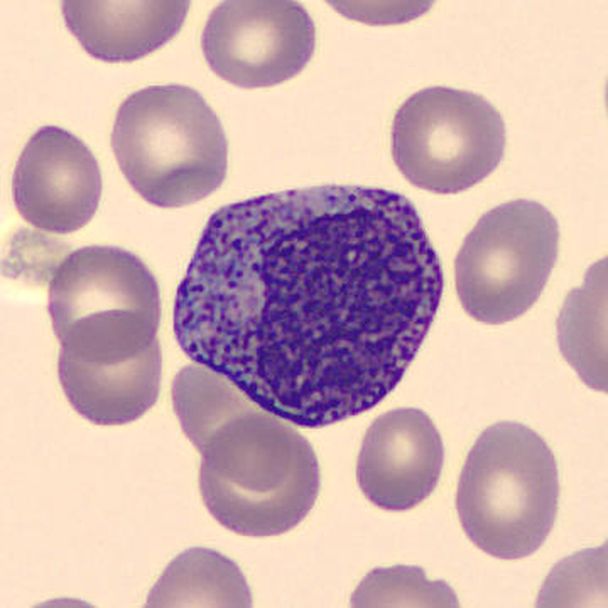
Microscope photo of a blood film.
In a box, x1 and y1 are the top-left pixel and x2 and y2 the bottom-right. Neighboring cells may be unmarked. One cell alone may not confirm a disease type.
x1=169 y1=180 x2=448 y2=433: promyelocyte